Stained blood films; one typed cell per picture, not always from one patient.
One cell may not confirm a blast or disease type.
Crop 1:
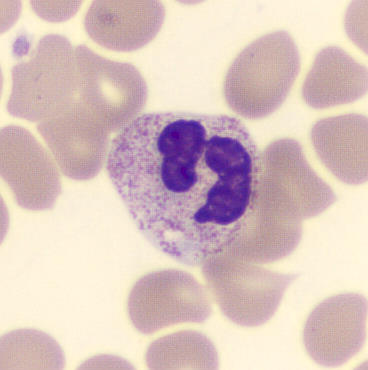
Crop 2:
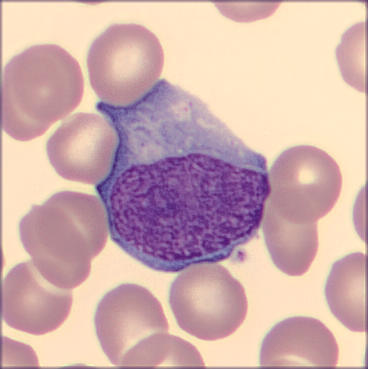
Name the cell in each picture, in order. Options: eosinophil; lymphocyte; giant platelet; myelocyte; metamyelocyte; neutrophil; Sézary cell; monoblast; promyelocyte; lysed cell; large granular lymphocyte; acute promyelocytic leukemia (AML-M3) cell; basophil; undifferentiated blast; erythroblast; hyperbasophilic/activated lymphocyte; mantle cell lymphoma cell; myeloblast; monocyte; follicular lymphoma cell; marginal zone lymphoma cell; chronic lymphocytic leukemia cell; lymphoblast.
Crop 1: neutrophil
Crop 2: hyperbasophilic/activated lymphocyte